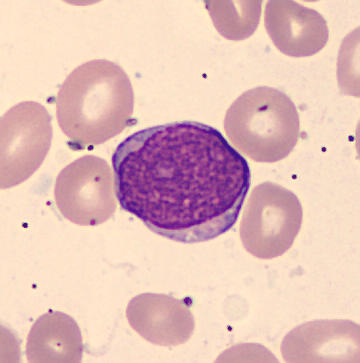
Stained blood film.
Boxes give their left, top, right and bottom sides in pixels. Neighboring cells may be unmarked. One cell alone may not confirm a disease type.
Myeloblast: left=110, top=118, right=252, bottom=245